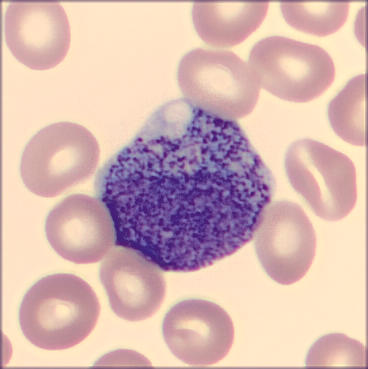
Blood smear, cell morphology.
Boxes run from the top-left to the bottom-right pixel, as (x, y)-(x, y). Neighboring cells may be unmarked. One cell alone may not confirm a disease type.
Myelocyte: (93, 98)-(275, 274)